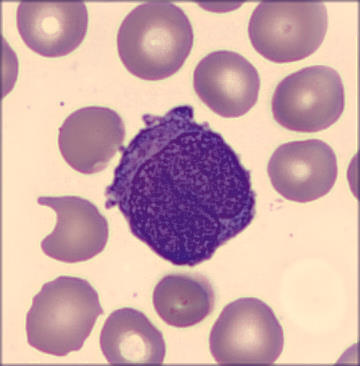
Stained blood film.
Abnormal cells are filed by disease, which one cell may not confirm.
Cell type: acute promyelocytic leukemia (AML-M3) cell.